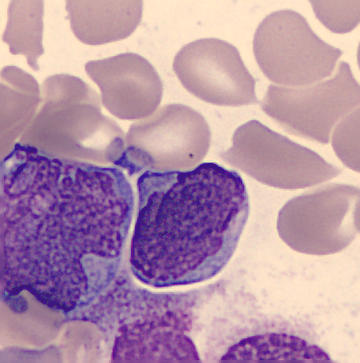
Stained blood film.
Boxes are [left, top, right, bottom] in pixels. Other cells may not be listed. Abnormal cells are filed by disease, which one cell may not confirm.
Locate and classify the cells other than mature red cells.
Myeloblast: [0, 134, 122, 304]
Monocyte: [129, 163, 360, 363]